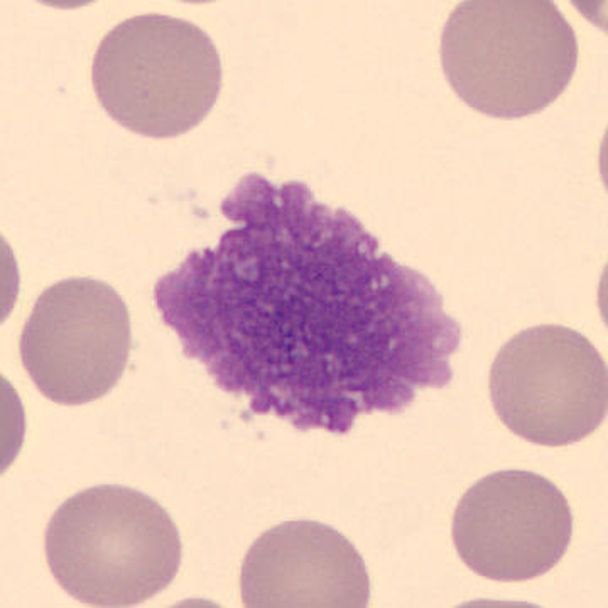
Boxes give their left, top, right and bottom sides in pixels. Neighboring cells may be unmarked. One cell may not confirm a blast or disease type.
Peripheral blood smear.
Lysed cell: left=154, top=176, right=458, bottom=436